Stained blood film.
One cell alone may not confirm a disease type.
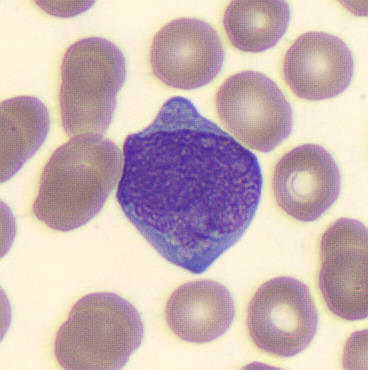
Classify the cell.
This is a myeloblast.